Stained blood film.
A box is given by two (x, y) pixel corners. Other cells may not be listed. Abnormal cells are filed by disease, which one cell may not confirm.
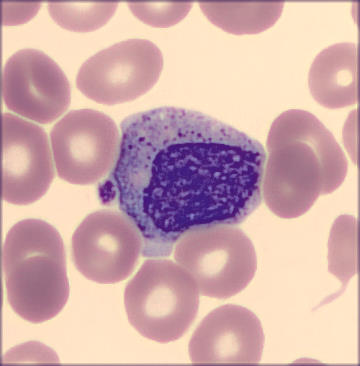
Myelocyte: (109, 103)-(266, 254)